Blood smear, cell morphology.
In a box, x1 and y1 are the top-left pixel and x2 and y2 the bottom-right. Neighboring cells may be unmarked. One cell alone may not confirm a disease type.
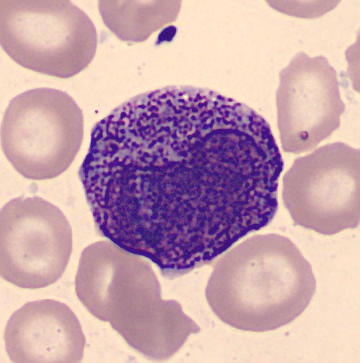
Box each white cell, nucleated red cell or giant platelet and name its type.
Promyelocyte: x1=78 y1=82 x2=284 y2=274